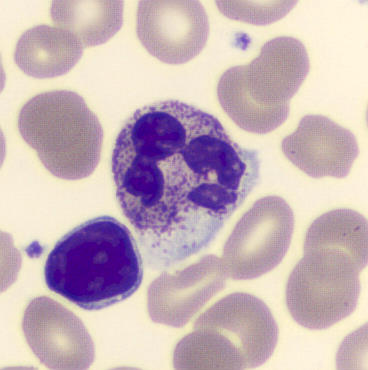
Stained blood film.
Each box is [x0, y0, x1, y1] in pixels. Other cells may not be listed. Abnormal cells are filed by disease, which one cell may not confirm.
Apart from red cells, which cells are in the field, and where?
Lymphocyte: [44, 212, 143, 311]
Neutrophil: [109, 97, 259, 266]